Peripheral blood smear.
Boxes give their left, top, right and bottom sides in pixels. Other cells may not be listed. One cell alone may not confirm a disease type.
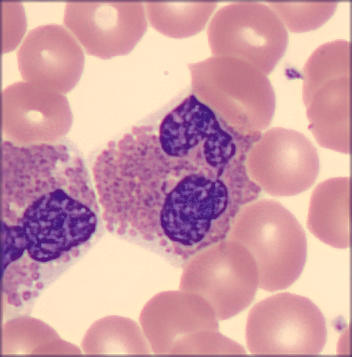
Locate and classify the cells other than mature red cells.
Eosinophil: left=1, top=133, right=100, bottom=319
Eosinophil: left=91, top=92, right=256, bottom=269